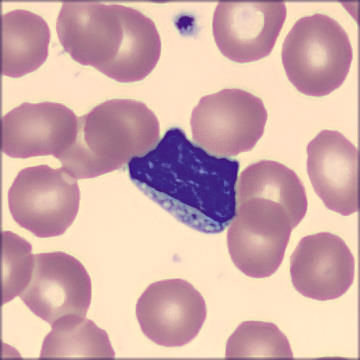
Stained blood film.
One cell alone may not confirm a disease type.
This is a chronic lymphocytic leukemia cell.